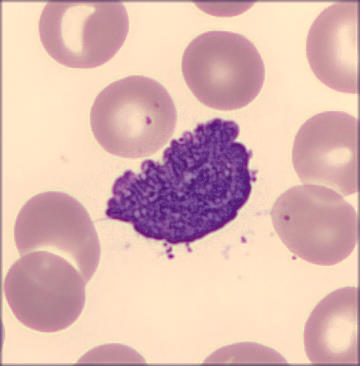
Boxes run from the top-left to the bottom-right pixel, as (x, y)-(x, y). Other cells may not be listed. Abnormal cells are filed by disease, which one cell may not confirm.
Microscope photo of a blood film.
(108, 117)-(255, 246): lysed cell